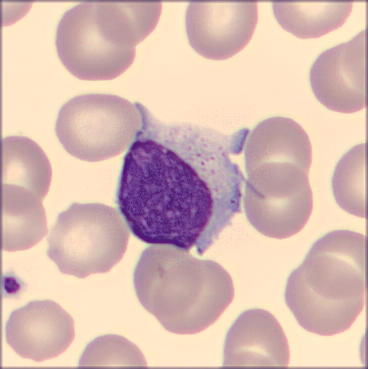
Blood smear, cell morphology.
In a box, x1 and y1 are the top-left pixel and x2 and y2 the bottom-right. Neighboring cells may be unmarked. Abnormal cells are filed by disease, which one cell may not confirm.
Large granular lymphocyte: x1=113 y1=119 x2=243 y2=256